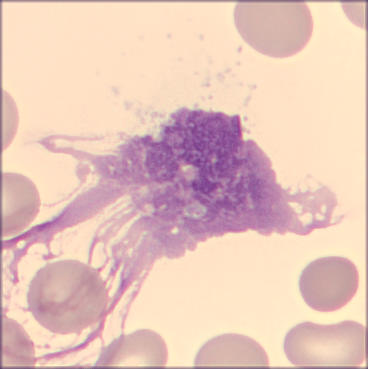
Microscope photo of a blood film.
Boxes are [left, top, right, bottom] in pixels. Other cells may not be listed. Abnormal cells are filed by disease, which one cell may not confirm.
[35, 110, 342, 252]: lysed cell